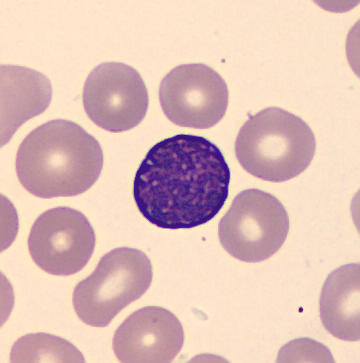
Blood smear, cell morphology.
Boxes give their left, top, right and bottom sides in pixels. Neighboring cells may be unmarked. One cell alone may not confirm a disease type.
Lymphocyte: left=132, top=131, right=229, bottom=229